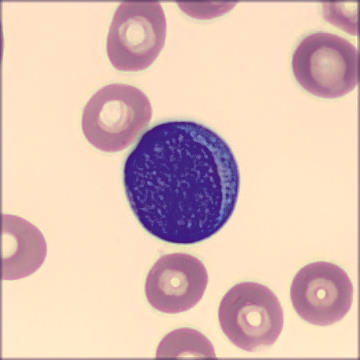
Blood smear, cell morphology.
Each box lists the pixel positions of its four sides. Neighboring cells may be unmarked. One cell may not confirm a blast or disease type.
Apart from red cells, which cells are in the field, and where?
Lymphoblast: left=121, top=117, right=243, bottom=245